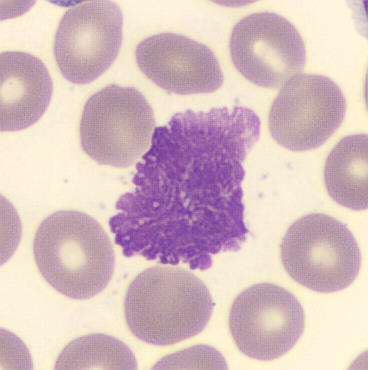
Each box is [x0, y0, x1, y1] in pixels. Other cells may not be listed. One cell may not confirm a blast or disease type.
Peripheral blood smear.
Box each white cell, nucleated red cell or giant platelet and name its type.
Lysed cell: [107, 106, 259, 271]